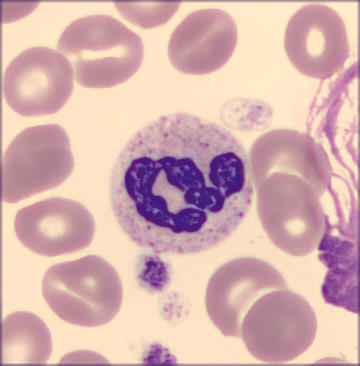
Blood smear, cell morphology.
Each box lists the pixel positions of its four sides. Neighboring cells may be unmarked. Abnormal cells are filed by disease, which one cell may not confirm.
left=108, top=111, right=254, bottom=257: neutrophil